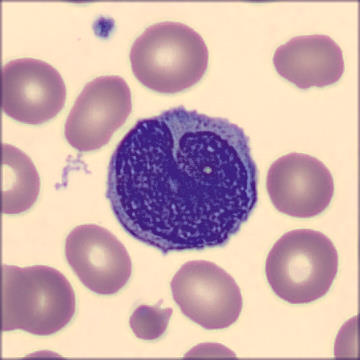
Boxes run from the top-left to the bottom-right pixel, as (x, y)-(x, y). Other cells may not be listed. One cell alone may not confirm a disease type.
Blood smear, cell morphology.
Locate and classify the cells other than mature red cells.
Acute promyelocytic leukemia (AML-M3) cell: (105, 105)-(261, 254)